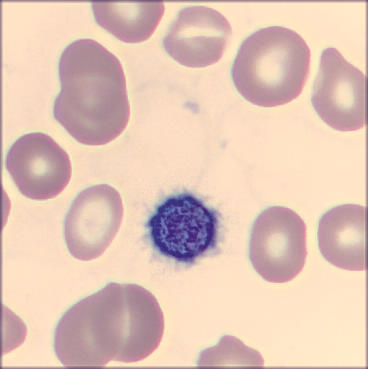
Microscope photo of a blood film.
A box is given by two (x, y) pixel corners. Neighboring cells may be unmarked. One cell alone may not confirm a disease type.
Giant platelet: (141, 188)-(223, 269)